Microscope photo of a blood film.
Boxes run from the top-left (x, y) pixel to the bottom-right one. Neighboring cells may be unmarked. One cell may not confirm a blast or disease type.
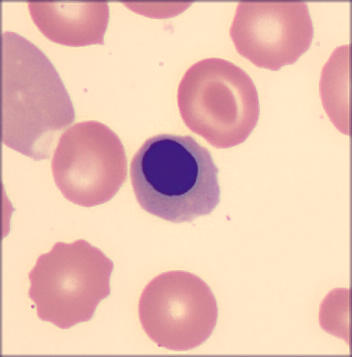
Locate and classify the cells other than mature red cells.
Erythroblast: (129, 132) to (219, 221)